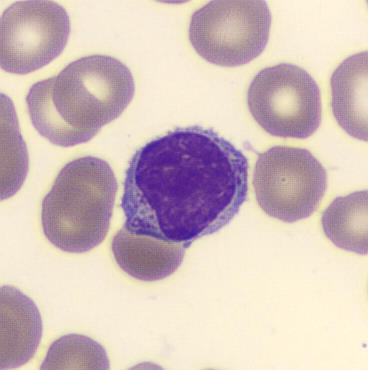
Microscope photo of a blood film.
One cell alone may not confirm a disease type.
Classified as a lymphocyte.